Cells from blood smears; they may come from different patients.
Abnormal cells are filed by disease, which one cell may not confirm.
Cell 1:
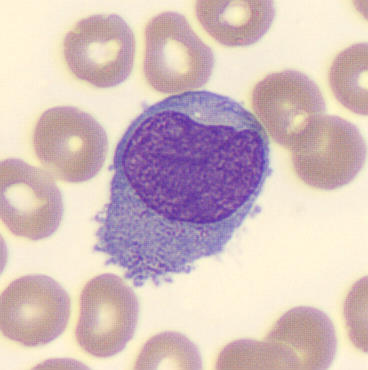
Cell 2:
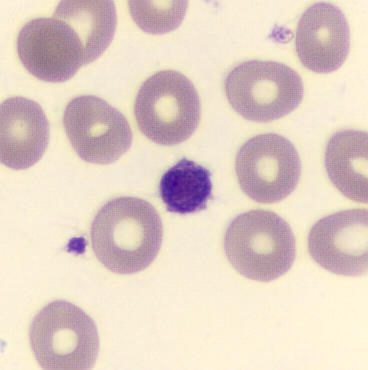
Cell 1: monoblast
Cell 2: giant platelet